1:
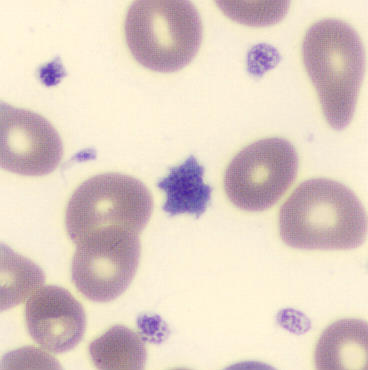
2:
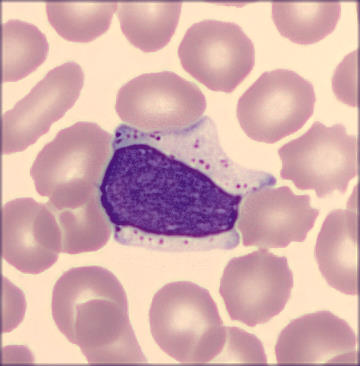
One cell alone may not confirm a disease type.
Separate pictures from peripheral blood smears.
1: giant platelet
2: large granular lymphocyte